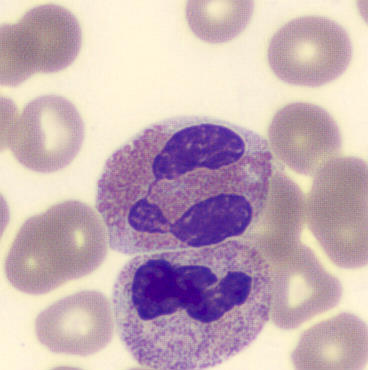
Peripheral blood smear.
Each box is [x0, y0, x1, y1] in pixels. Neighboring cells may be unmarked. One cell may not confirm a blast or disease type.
[96, 112, 279, 254]: eosinophil